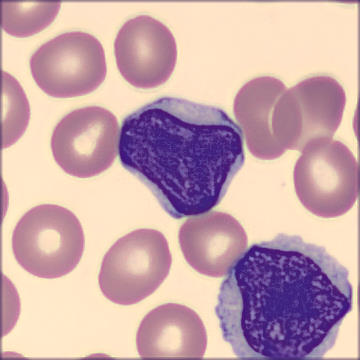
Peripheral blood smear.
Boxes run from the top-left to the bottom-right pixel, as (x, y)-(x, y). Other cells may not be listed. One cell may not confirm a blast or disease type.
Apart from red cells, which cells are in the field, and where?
Chronic lymphocytic leukemia cell: (119, 94)-(244, 218)
Chronic lymphocytic leukemia cell: (214, 231)-(352, 360)